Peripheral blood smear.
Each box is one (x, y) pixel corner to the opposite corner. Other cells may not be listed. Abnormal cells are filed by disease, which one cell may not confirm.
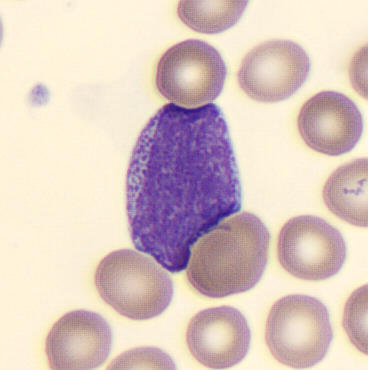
Myeloblast: (120, 97) to (245, 275)